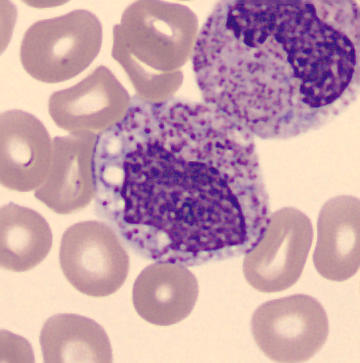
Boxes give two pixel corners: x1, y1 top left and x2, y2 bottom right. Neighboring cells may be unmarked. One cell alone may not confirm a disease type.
Blood smear, cell morphology.
Myelocyte: x1=90 y1=95 x2=271 y2=269